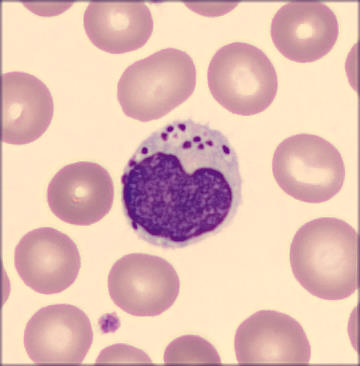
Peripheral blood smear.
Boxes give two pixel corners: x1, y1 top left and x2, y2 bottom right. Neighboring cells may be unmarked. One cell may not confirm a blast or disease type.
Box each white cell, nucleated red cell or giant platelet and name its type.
Large granular lymphocyte: x1=119 y1=119 x2=242 y2=250